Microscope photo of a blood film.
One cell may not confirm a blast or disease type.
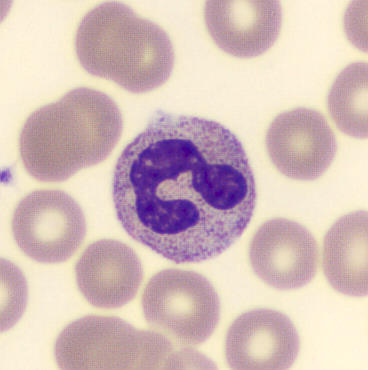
This is a neutrophil.